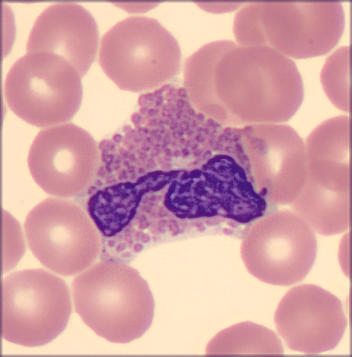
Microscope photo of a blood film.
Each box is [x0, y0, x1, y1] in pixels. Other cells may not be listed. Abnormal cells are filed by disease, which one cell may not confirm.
Eosinophil: [84, 83, 266, 264]